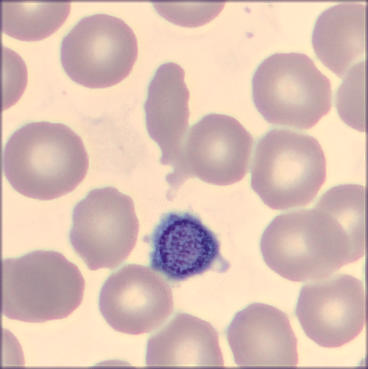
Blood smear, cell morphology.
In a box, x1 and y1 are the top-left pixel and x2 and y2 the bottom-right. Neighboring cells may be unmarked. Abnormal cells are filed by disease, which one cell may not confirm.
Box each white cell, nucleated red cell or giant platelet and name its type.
Giant platelet: x1=145 y1=209 x2=225 y2=282